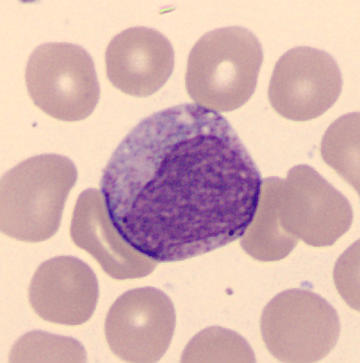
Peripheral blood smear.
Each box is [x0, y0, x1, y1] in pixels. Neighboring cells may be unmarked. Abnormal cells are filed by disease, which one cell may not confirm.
[87, 102, 264, 268]: myelocyte